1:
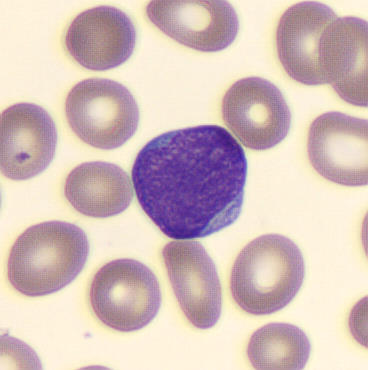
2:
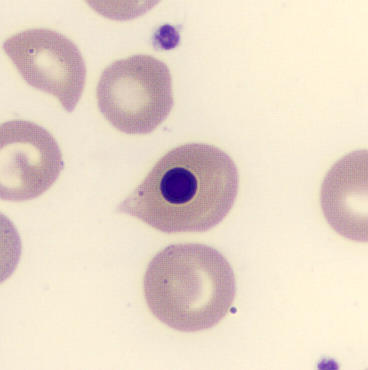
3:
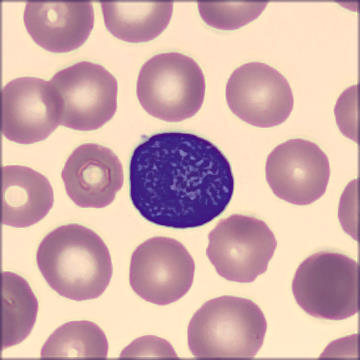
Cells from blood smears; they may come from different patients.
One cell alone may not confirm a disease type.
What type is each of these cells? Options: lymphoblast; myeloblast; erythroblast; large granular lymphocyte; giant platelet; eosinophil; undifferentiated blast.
1: lymphoblast
2: erythroblast
3: lymphoblast